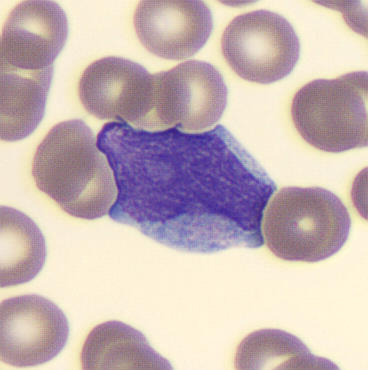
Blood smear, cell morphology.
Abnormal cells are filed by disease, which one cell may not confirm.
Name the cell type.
Myeloblast.